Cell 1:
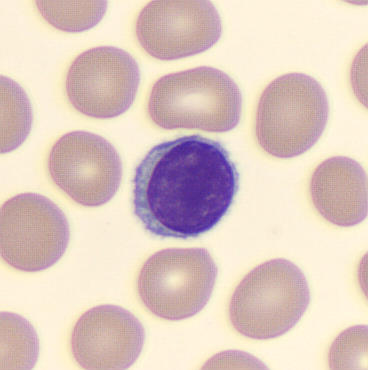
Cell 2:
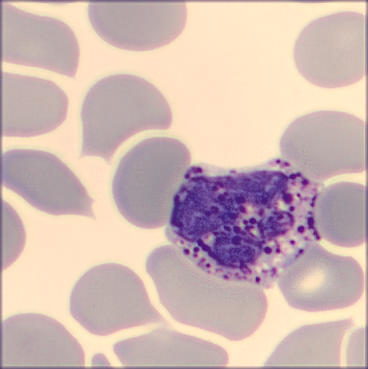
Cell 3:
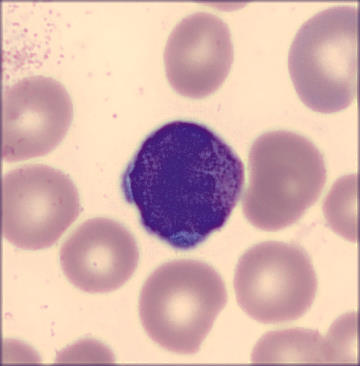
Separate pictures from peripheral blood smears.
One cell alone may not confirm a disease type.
Cell 1: chronic lymphocytic leukemia cell
Cell 2: basophil
Cell 3: acute promyelocytic leukemia (AML-M3) cell